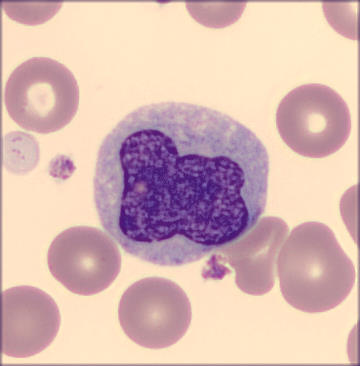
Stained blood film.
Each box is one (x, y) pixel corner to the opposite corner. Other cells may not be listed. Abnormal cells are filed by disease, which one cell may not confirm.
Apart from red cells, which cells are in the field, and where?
Monocyte: (91, 99) to (270, 268)